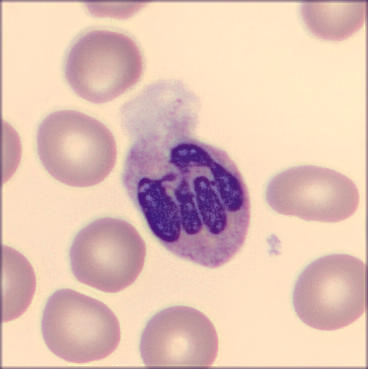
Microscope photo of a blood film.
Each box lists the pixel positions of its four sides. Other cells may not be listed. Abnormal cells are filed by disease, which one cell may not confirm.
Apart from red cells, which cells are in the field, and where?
Neutrophil: left=122, top=96, right=251, bottom=272